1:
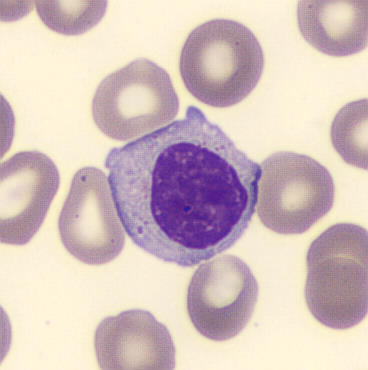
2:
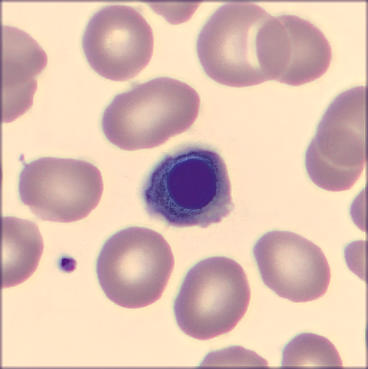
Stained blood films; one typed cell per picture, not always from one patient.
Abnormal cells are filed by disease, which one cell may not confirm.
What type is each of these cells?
1: large granular lymphocyte
2: erythroblast